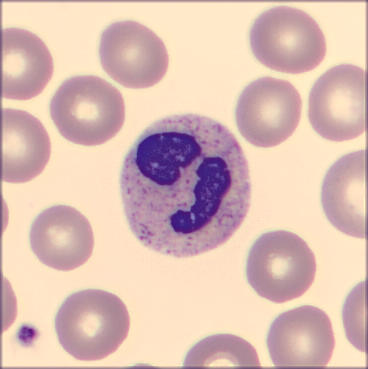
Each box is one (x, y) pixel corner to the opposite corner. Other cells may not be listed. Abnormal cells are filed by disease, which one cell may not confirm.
Stained blood film.
(117, 112) to (253, 260): neutrophil